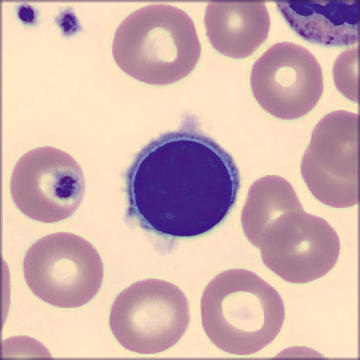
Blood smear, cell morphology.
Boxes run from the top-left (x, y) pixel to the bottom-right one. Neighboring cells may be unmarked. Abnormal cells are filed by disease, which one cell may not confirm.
Sézary cell: (124, 122) to (240, 243)